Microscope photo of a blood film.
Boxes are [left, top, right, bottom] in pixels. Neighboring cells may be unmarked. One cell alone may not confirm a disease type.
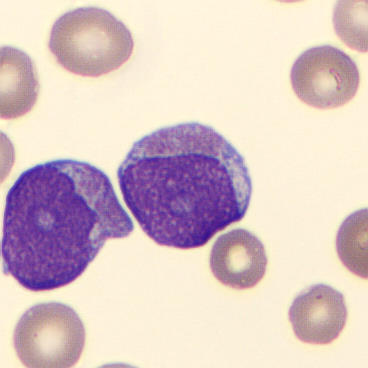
Myeloblast: [0, 154, 133, 295]
Myeloblast: [116, 119, 255, 250]